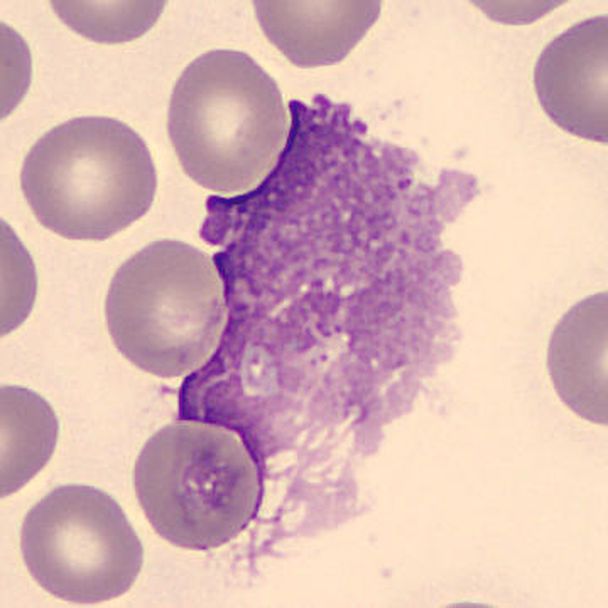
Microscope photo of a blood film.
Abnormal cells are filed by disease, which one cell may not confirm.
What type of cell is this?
Lysed cell.